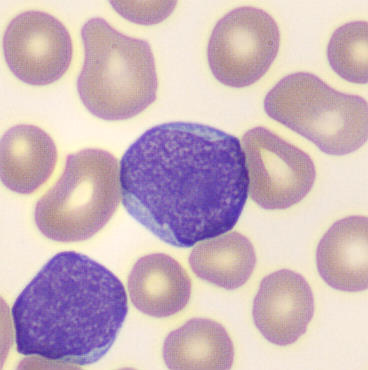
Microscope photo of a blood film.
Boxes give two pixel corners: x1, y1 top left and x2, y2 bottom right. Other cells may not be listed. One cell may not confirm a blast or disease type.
Undifferentiated blast: x1=11 y1=247 x2=131 y2=368
Undifferentiated blast: x1=115 y1=116 x2=253 y2=250